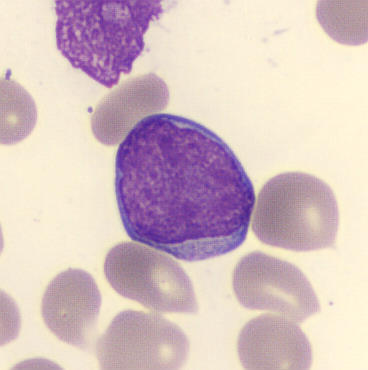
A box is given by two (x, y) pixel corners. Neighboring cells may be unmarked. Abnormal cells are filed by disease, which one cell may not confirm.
Peripheral blood smear.
Undifferentiated blast: (110, 112)-(256, 263)